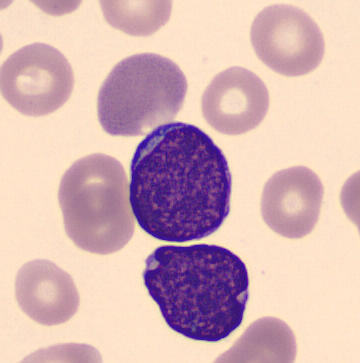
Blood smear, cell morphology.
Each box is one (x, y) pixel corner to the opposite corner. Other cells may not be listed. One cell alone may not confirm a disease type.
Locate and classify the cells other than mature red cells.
Lymphoblast: (126, 120) to (234, 244)
Lymphoblast: (142, 241) to (250, 344)